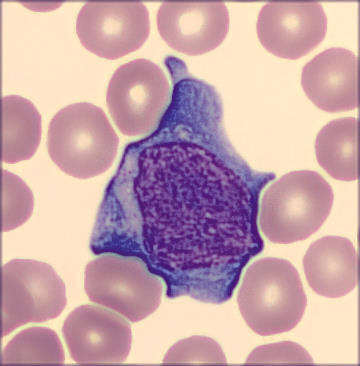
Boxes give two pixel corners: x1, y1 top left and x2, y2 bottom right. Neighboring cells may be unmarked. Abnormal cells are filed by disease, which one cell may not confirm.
Stained blood film.
Hyperbasophilic/activated lymphocyte: x1=90 y1=73 x2=262 y2=304